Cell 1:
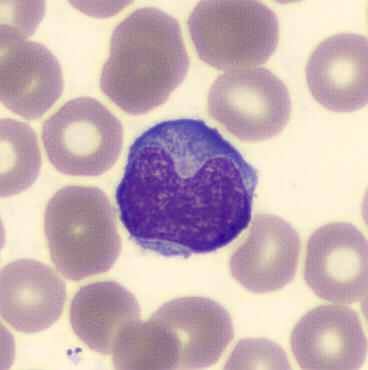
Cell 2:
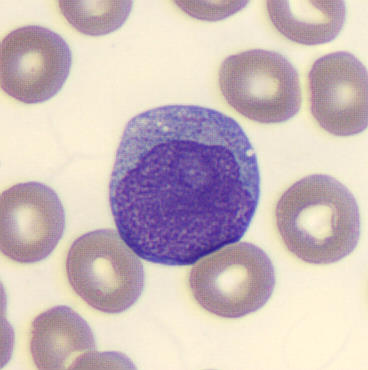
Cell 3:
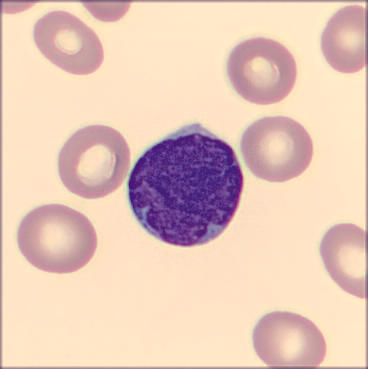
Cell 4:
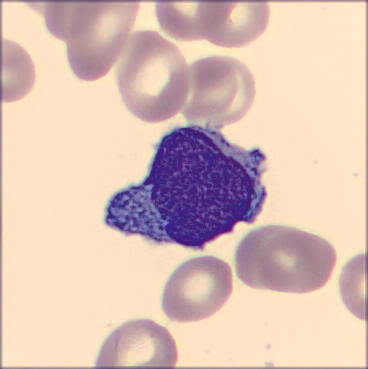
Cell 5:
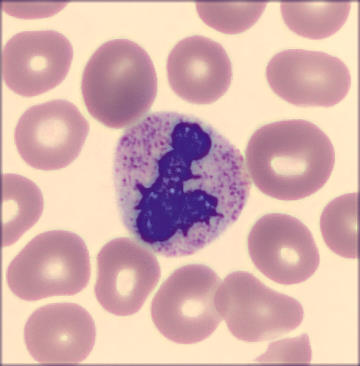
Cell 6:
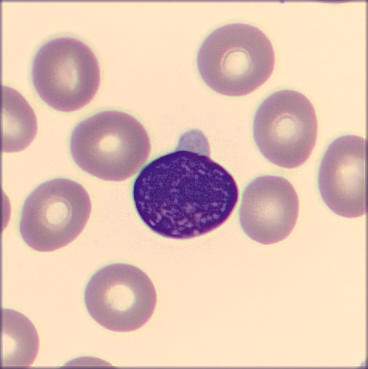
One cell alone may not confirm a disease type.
Separate pictures from peripheral blood smears.
Cell 1: hyperbasophilic/activated lymphocyte
Cell 2: myeloblast
Cell 3: lymphoblast
Cell 4: acute promyelocytic leukemia (AML-M3) cell
Cell 5: neutrophil
Cell 6: lymphoblast